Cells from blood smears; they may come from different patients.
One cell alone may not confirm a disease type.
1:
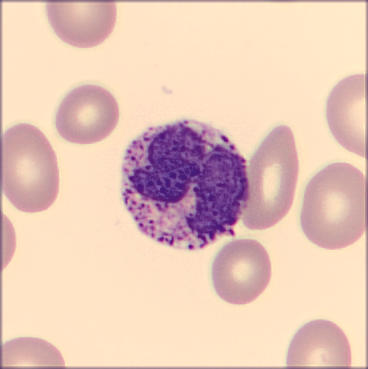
Basophil.
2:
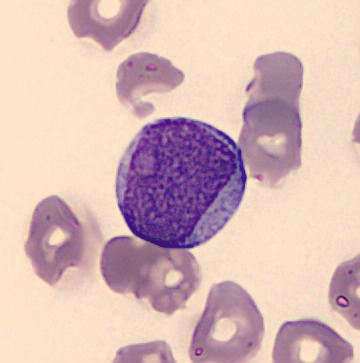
Myeloblast.
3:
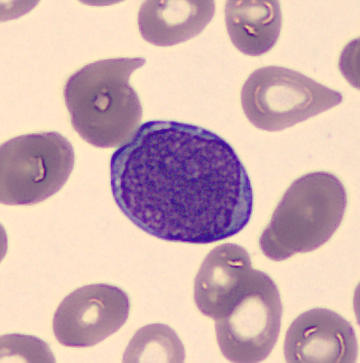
Undifferentiated blast.
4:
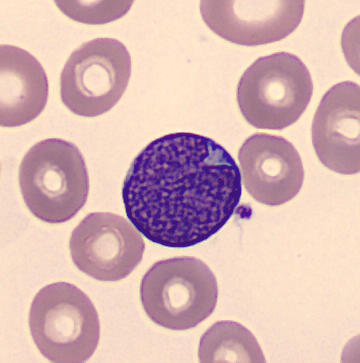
Monoblast.